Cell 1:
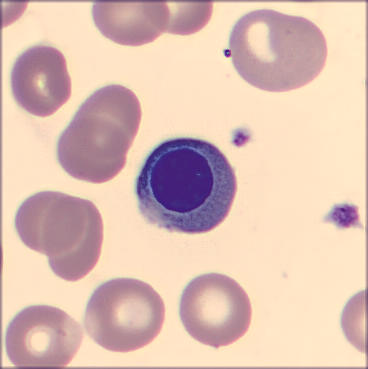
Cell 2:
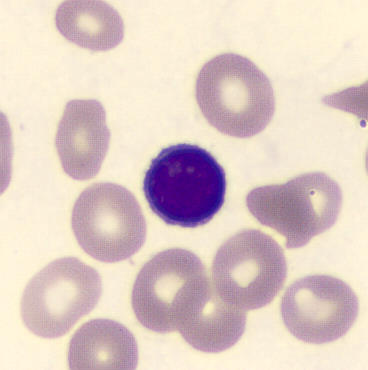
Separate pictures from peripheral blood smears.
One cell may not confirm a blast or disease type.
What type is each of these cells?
Cell 1: erythroblast
Cell 2: lymphocyte